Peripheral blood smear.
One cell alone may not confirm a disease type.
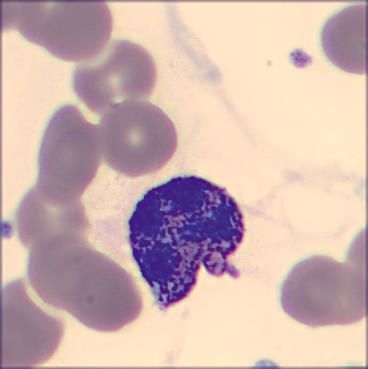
The cell is a basophil.